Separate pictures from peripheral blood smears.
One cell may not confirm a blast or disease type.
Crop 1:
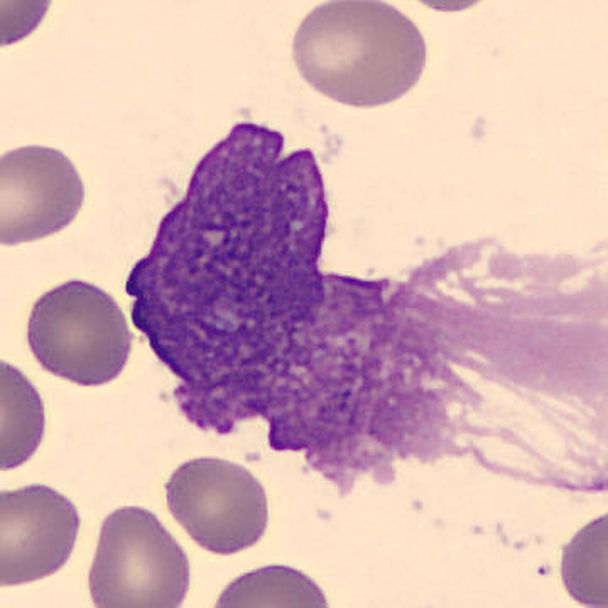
Lysed cell.
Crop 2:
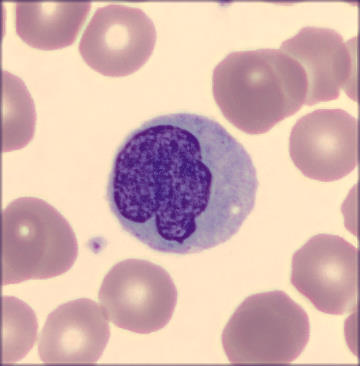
Monocyte.
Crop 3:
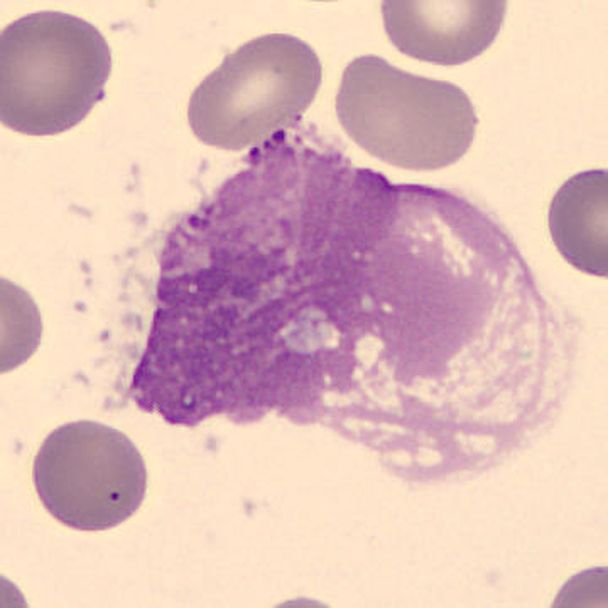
Lysed cell.
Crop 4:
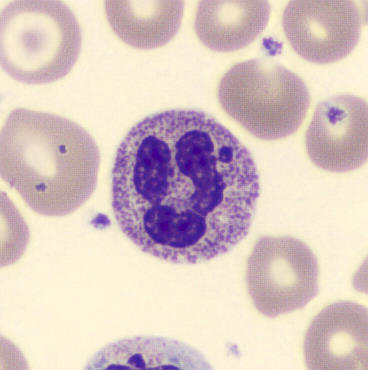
Neutrophil.
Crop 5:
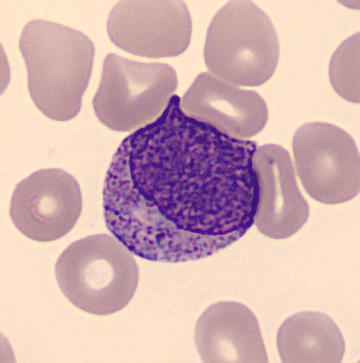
Myelocyte.
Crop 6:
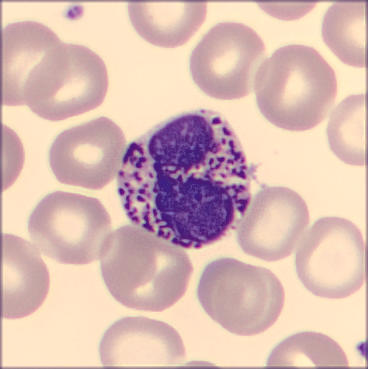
Basophil.